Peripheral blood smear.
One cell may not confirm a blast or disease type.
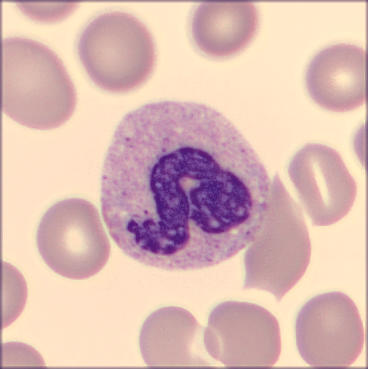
Neutrophil.